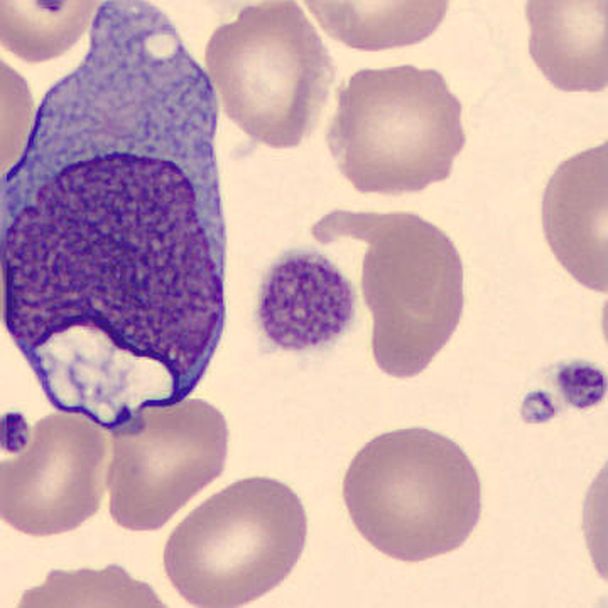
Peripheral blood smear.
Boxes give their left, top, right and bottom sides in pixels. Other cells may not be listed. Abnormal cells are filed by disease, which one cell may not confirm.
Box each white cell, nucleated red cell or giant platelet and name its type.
Lymphoblast: left=0, top=0, right=222, bottom=444